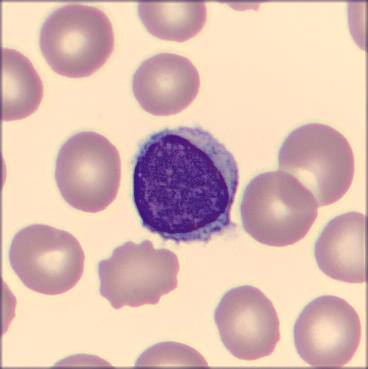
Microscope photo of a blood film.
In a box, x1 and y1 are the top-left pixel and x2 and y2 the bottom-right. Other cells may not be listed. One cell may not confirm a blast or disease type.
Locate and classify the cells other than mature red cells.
Lymphocyte: x1=129 y1=124 x2=239 y2=247